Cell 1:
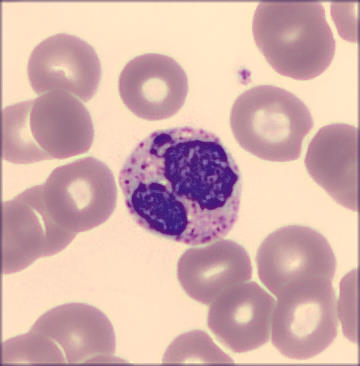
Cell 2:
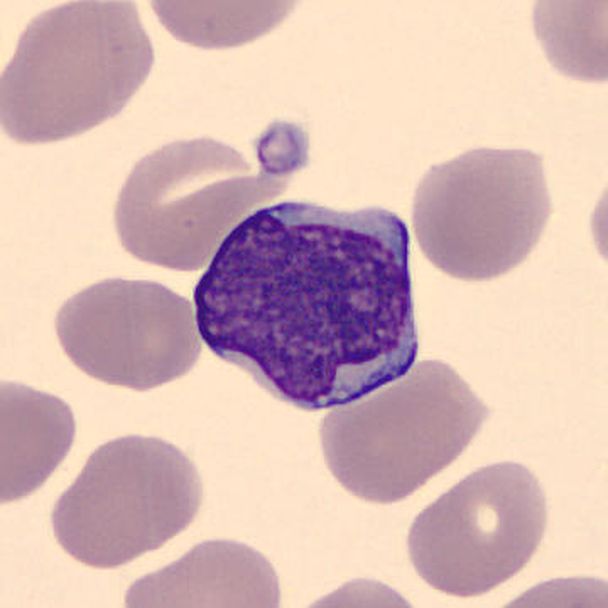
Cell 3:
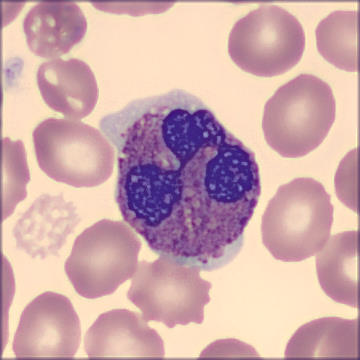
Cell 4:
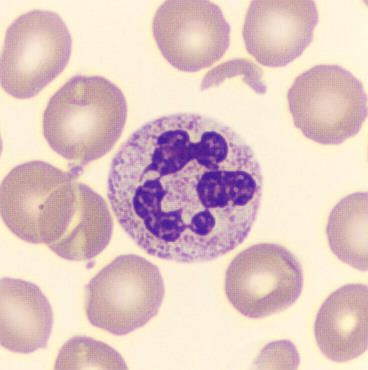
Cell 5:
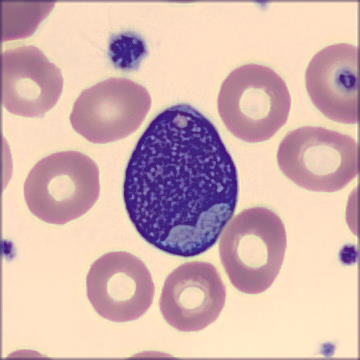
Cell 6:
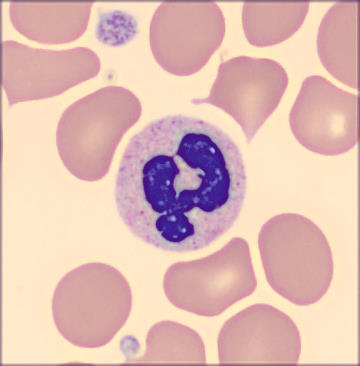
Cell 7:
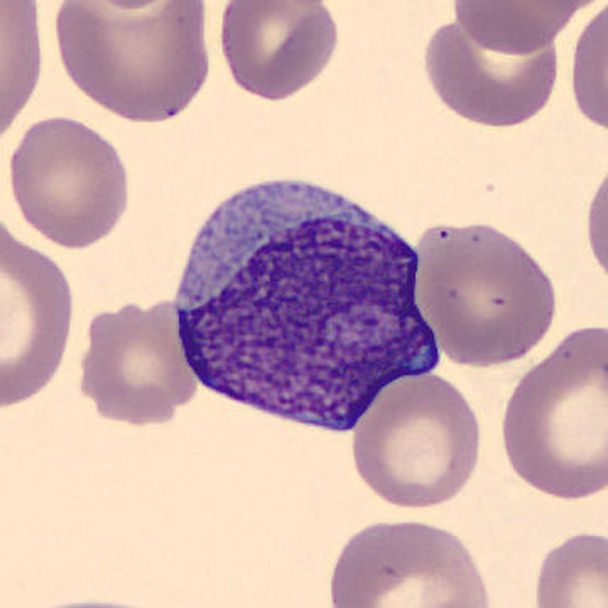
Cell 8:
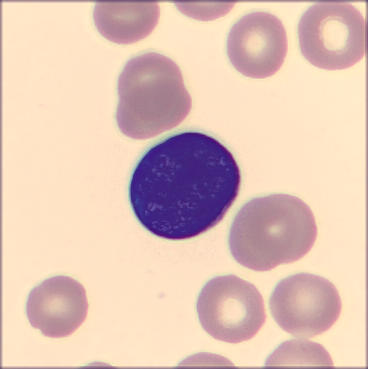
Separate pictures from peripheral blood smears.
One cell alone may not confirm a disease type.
Cell 1: basophil
Cell 2: marginal zone lymphoma cell
Cell 3: eosinophil
Cell 4: neutrophil
Cell 5: undifferentiated blast
Cell 6: neutrophil
Cell 7: myeloblast
Cell 8: lymphoblast